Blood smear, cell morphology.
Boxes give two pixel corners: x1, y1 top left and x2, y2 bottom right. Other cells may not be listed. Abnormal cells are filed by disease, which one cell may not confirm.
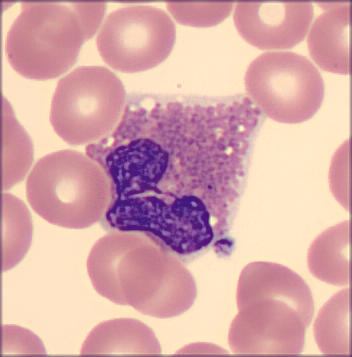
x1=87 y1=89 x2=261 y2=262: eosinophil